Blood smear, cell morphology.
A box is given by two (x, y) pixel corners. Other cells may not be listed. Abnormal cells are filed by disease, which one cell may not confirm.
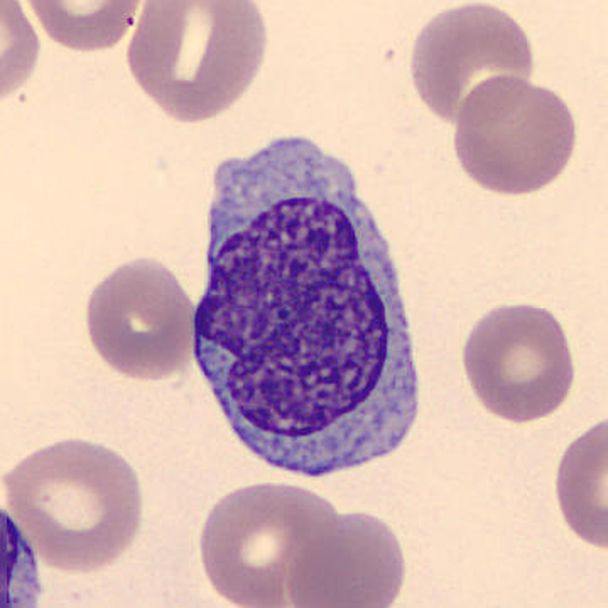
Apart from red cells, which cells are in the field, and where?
Monoblast: (0, 486)-(43, 604)
Monoblast: (188, 134)-(423, 480)